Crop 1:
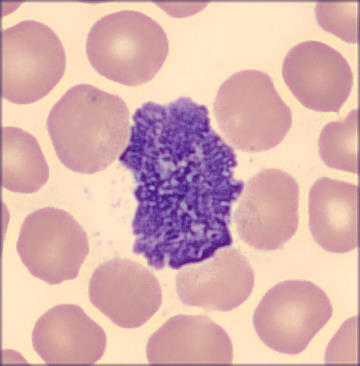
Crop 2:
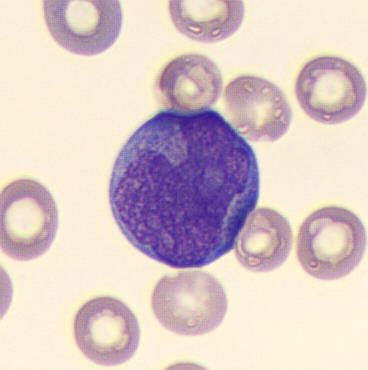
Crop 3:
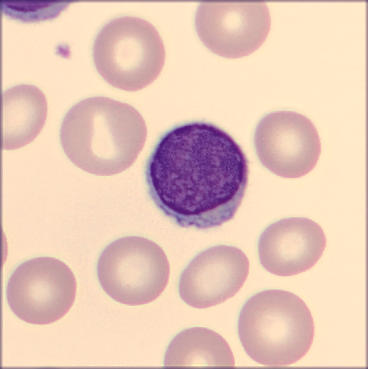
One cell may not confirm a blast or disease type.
Stained blood films; one typed cell per picture, not always from one patient.
Crop 1: lysed cell
Crop 2: acute promyelocytic leukemia (AML-M3) cell
Crop 3: marginal zone lymphoma cell